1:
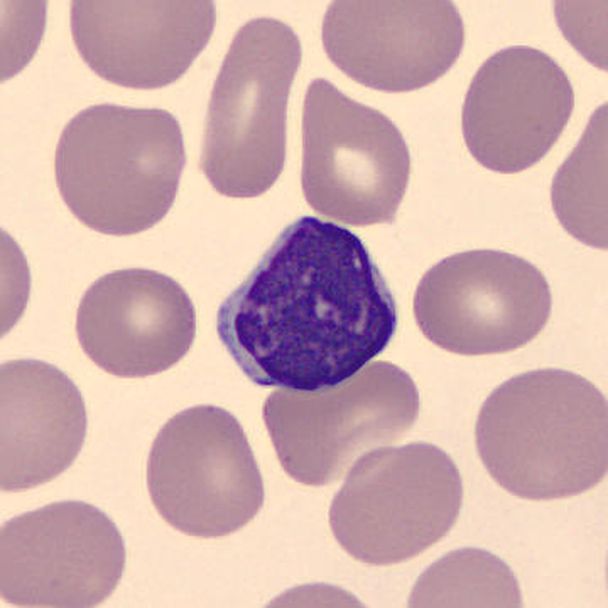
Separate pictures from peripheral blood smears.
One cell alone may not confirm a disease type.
Chronic lymphocytic leukemia cell.
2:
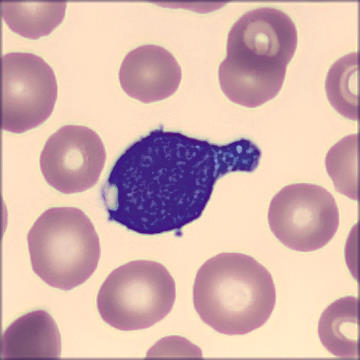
Lymphoblast.
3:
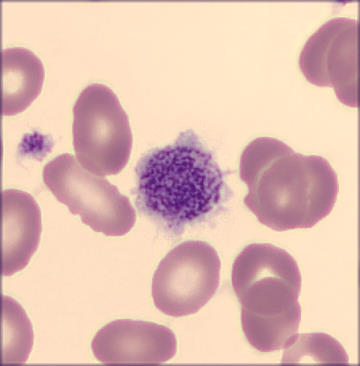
Giant platelet.
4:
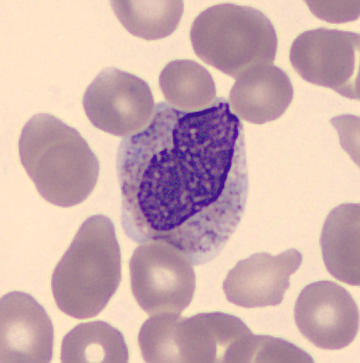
Metamyelocyte.
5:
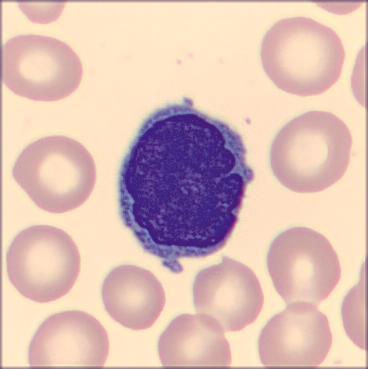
Sézary cell.
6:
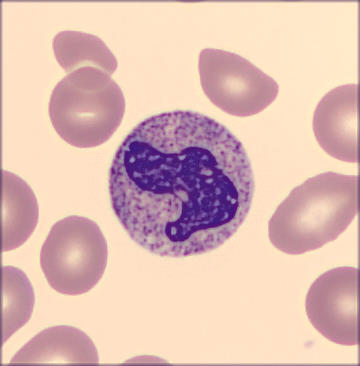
Neutrophil.